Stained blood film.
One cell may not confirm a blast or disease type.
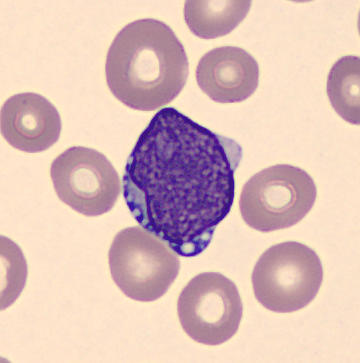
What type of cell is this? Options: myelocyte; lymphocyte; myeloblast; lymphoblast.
Lymphoblast.